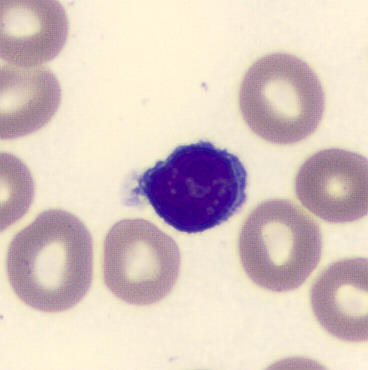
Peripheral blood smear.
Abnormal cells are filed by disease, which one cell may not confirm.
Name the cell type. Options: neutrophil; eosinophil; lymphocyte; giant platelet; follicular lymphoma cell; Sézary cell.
The cell is a lymphocyte.